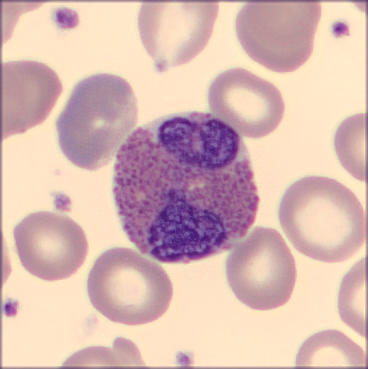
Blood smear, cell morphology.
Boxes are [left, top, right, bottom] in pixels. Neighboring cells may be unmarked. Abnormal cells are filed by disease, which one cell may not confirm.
[110, 110, 259, 264]: eosinophil